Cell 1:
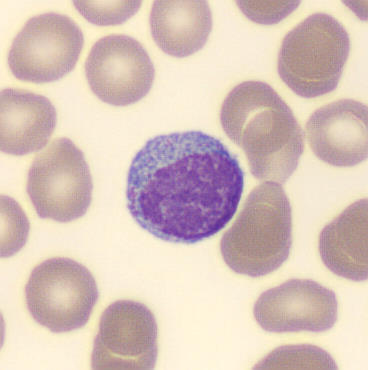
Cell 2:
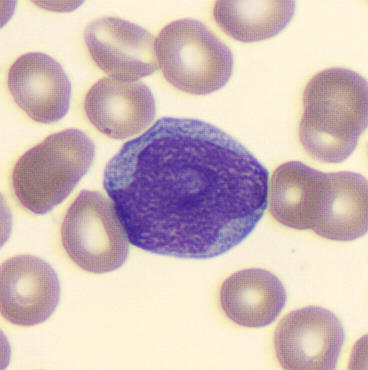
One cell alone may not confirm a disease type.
Separate pictures from peripheral blood smears.
Cell 1: large granular lymphocyte
Cell 2: myeloblast